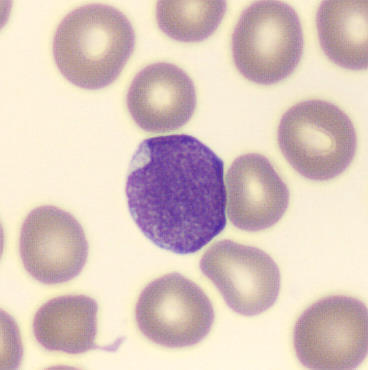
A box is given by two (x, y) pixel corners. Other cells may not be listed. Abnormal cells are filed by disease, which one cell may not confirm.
Stained blood film.
Undifferentiated blast: (124, 132)-(227, 256)